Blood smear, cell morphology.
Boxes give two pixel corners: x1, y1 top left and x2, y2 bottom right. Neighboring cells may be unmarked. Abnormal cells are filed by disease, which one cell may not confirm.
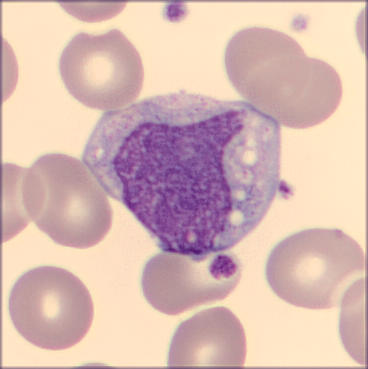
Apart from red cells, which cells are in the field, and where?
Monocyte: x1=82 y1=86 x2=283 y2=257